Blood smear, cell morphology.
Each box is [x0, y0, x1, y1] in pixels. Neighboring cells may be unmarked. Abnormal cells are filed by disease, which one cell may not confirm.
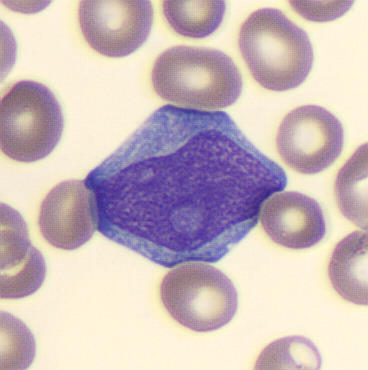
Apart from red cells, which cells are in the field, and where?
Myeloblast: [79, 97, 289, 275]